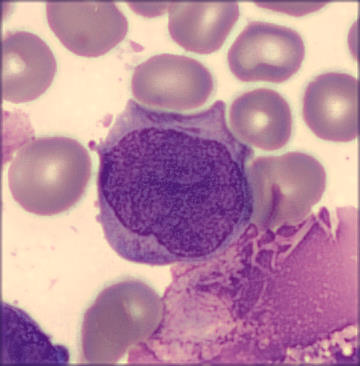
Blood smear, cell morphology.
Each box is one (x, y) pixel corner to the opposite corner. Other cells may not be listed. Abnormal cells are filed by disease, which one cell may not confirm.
(93, 100) to (257, 270): acute promyelocytic leukemia (AML-M3) cell
(259, 198) to (351, 366): lysed cell